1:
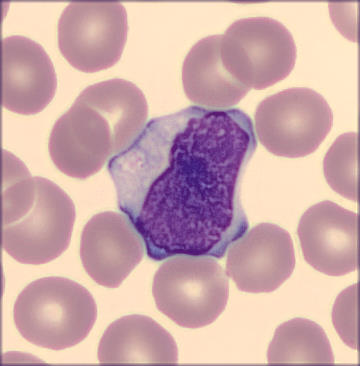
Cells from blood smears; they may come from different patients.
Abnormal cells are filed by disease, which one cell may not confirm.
Hyperbasophilic/activated lymphocyte.
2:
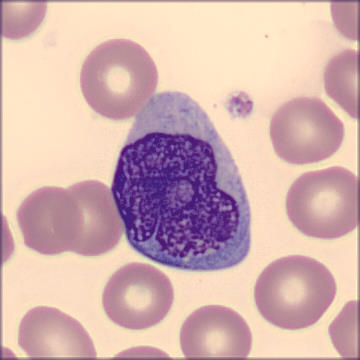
Mantle cell lymphoma cell.